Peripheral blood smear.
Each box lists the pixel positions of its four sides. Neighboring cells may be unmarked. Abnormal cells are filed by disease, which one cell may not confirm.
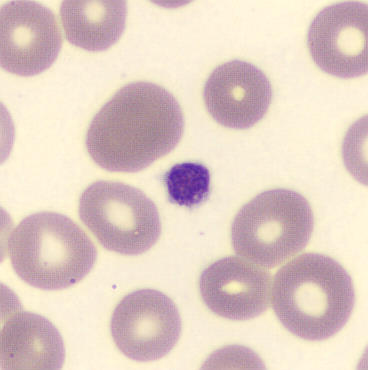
Giant platelet: left=162, top=152, right=227, bottom=215